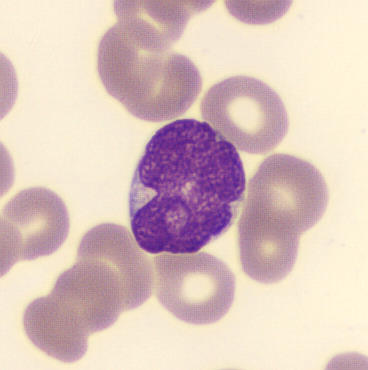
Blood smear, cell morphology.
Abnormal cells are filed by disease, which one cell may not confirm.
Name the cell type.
The cell is a monoblast.